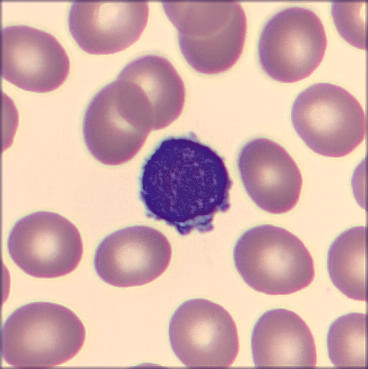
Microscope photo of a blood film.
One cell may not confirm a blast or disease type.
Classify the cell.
Lymphocyte.